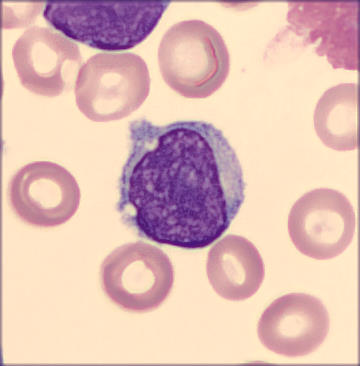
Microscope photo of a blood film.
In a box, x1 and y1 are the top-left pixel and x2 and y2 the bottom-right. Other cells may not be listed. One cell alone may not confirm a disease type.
x1=115 y1=118 x2=246 y2=250: chronic lymphocytic leukemia cell